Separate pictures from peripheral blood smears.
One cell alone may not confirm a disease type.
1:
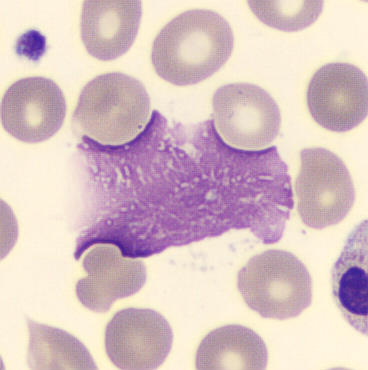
Lysed cell.
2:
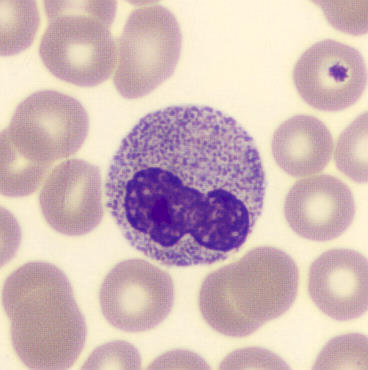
Neutrophil.
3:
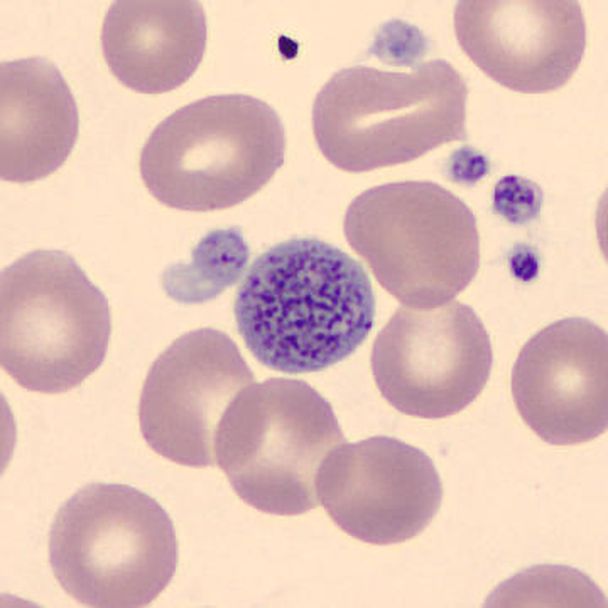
Giant platelet.